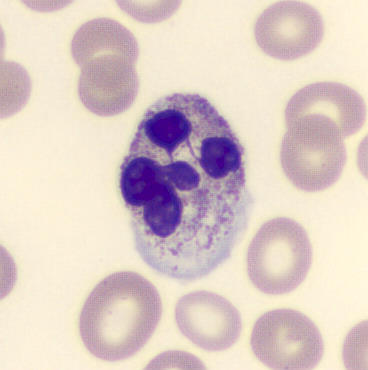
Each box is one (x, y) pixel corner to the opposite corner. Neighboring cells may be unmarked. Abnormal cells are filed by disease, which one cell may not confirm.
Microscope photo of a blood film.
(115, 87) to (255, 286): neutrophil